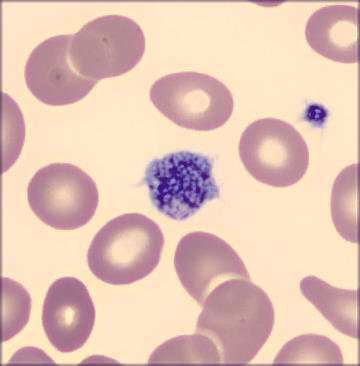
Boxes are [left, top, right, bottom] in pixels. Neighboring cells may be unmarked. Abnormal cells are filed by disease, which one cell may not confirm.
Blood smear, cell morphology.
[138, 151, 222, 219]: giant platelet